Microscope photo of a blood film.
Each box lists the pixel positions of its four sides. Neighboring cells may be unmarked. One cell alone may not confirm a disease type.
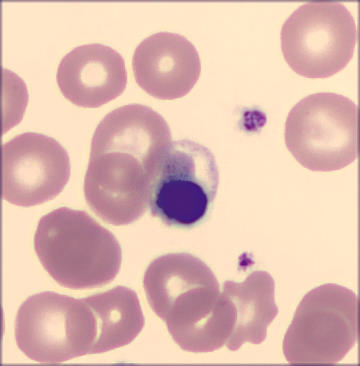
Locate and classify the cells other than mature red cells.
Erythroblast: left=147, top=138, right=221, bottom=228